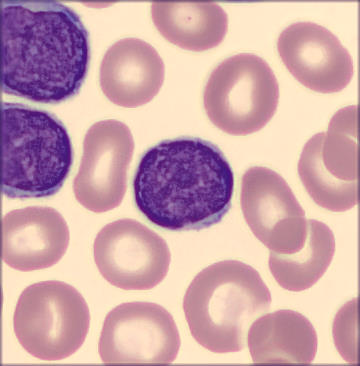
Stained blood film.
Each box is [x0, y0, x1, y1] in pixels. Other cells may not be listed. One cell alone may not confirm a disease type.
[0, 0, 92, 104]: chronic lymphocytic leukemia cell
[0, 104, 75, 201]: chronic lymphocytic leukemia cell
[132, 134, 234, 233]: chronic lymphocytic leukemia cell
3 cells are marked: chronic lymphocytic leukemia cell (3).